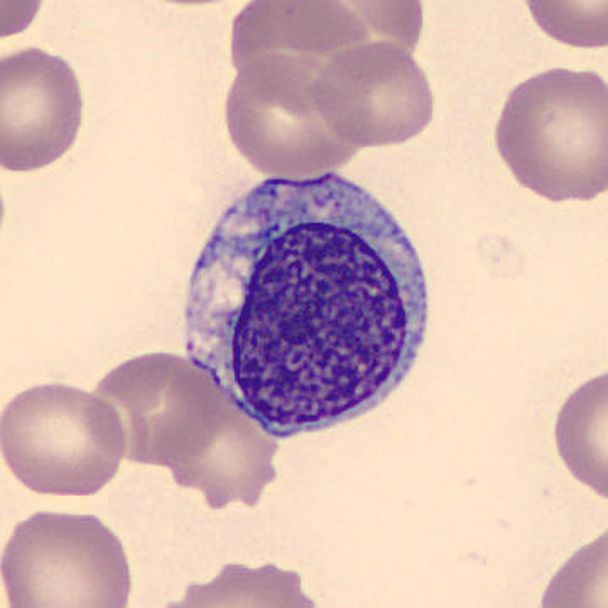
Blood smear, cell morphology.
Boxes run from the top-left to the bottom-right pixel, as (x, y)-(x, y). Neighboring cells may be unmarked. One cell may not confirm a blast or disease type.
Monoblast: (183, 171)-(433, 438)